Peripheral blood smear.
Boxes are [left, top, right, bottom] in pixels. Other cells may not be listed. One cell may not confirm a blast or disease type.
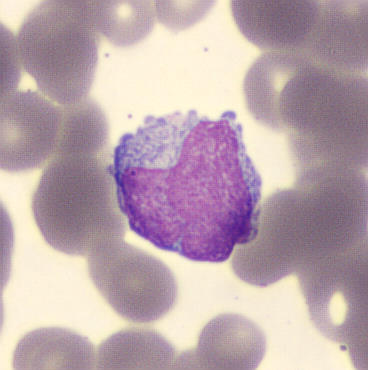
[109, 107, 264, 263]: monoblast